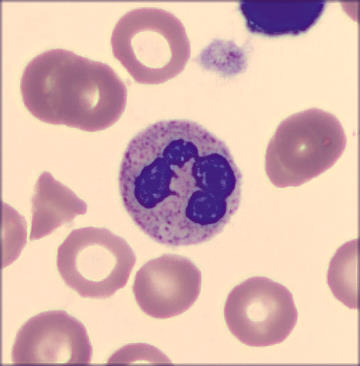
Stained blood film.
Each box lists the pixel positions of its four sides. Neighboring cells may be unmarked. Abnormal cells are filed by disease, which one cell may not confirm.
Neutrophil: left=117, top=117, right=243, bottom=247